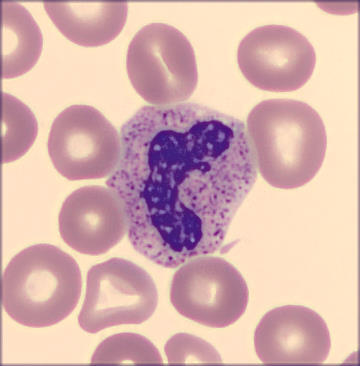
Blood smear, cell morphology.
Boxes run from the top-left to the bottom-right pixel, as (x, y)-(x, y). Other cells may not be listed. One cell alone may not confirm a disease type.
Neutrophil: (106, 100)-(257, 269)